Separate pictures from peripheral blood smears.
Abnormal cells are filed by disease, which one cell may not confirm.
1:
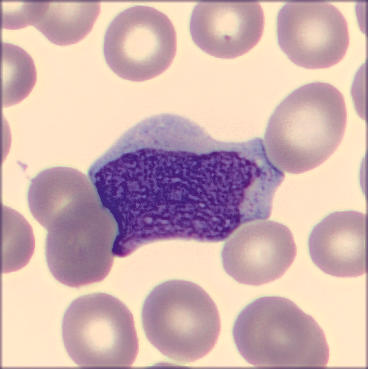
Myeloblast.
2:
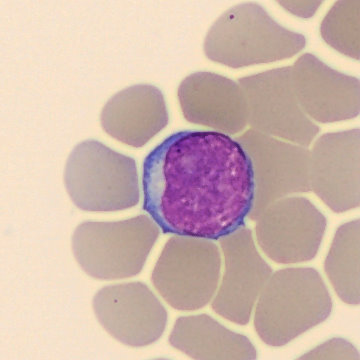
Lymphocyte.
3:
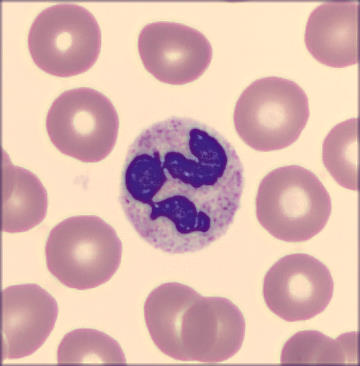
Neutrophil.
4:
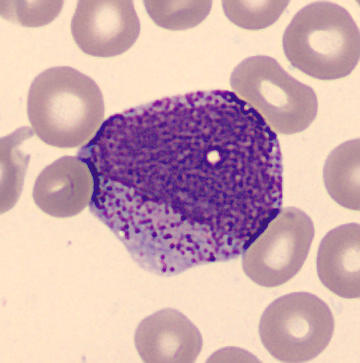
Promyelocyte.